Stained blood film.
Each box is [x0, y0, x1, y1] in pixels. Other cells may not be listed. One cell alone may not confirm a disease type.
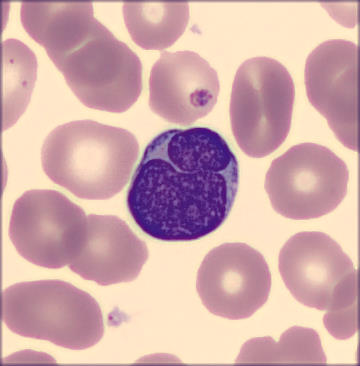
[125, 124, 241, 243]: follicular lymphoma cell